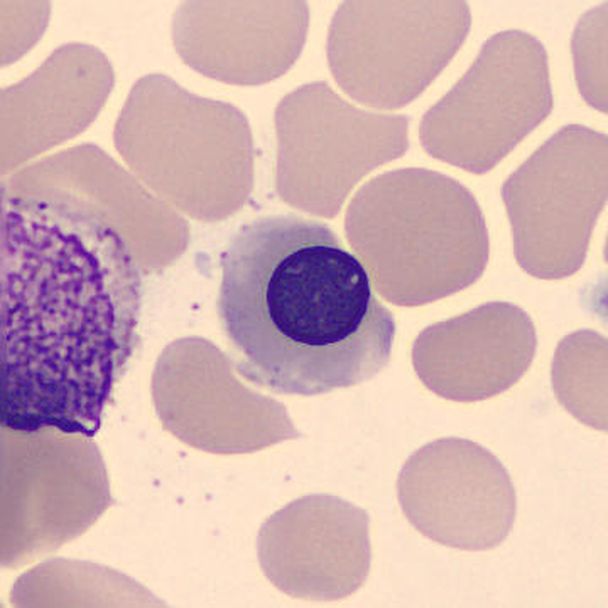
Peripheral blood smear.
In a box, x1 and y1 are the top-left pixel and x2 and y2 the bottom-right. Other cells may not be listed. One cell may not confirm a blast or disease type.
x1=215 y1=215 x2=394 y2=398: erythroblast